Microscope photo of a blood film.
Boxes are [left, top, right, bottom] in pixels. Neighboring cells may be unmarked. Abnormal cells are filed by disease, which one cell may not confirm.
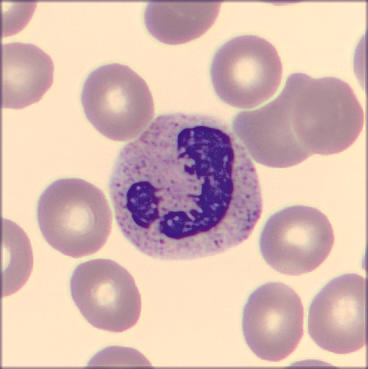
Neutrophil: [107, 110, 262, 262]